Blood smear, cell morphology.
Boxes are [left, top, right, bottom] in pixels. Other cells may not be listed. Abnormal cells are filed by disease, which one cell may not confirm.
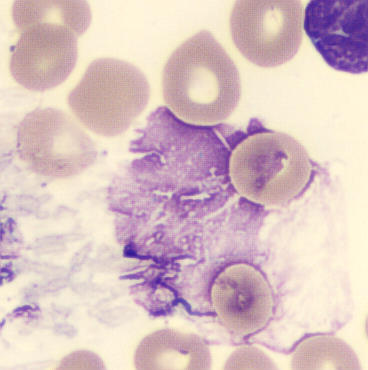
[108, 111, 314, 325]: lysed cell